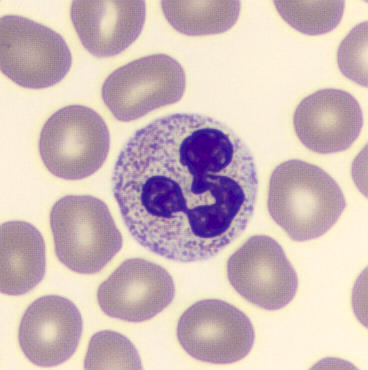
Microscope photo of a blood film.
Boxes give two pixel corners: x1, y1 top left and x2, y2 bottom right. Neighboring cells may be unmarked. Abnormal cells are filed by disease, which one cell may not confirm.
x1=110 y1=110 x2=260 y2=265: neutrophil